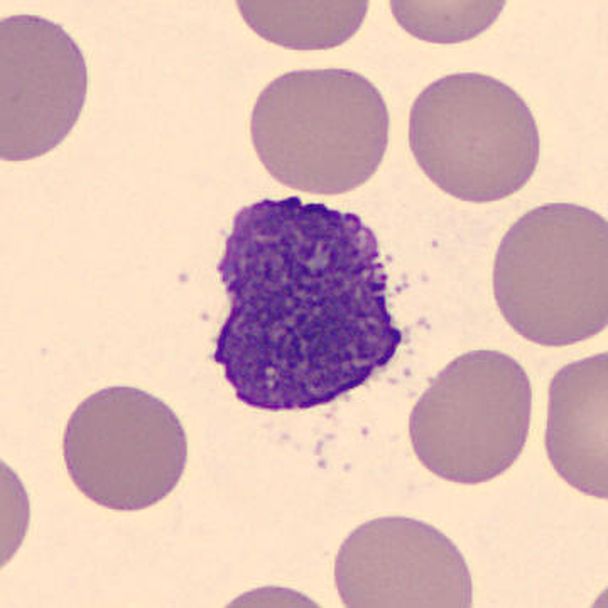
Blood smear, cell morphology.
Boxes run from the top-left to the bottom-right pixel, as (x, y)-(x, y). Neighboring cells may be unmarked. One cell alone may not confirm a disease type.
Lysed cell: (212, 193)-(402, 413)